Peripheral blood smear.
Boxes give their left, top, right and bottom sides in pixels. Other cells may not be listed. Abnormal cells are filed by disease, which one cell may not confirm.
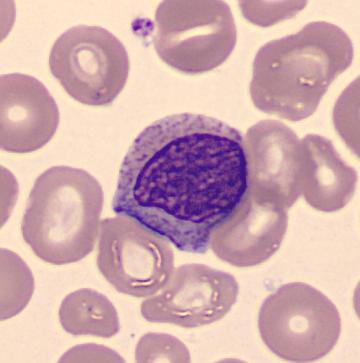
left=111, top=111, right=252, bottom=253: myelocyte